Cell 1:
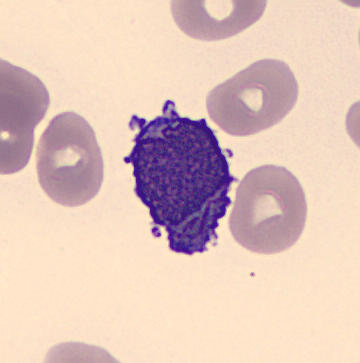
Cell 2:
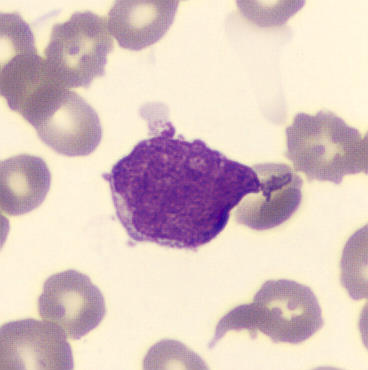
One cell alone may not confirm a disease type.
Stained blood films; one typed cell per picture, not always from one patient.
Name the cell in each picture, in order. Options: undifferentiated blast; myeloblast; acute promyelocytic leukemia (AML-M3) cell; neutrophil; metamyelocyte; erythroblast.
Cell 1: acute promyelocytic leukemia (AML-M3) cell
Cell 2: acute promyelocytic leukemia (AML-M3) cell